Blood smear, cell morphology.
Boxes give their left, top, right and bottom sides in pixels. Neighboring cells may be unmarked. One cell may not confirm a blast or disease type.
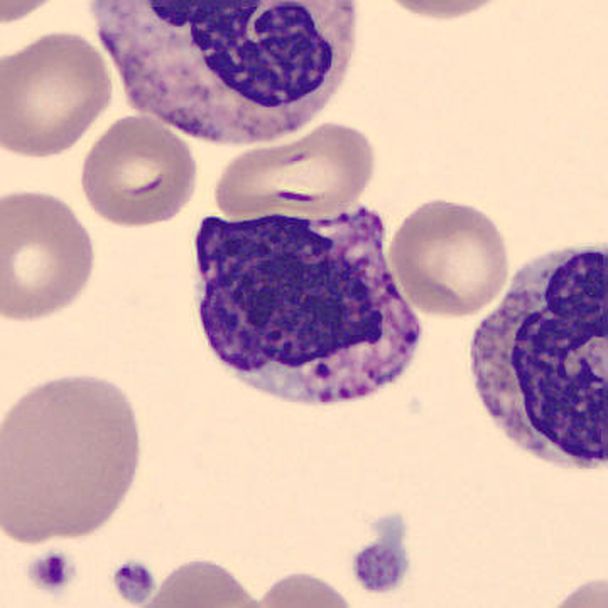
left=191, top=183, right=423, bottom=409: basophil